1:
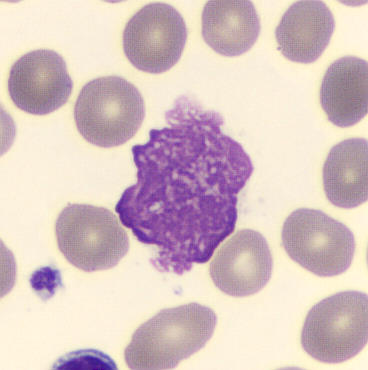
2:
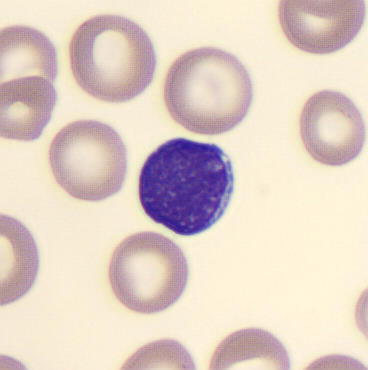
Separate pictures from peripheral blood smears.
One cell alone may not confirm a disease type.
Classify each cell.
1: lysed cell
2: lymphoblast